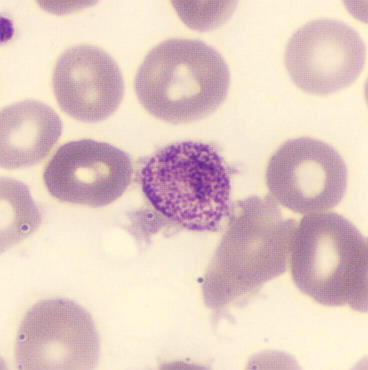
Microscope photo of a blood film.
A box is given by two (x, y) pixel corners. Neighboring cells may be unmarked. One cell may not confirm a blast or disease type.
Giant platelet: (133, 137)-(233, 239)